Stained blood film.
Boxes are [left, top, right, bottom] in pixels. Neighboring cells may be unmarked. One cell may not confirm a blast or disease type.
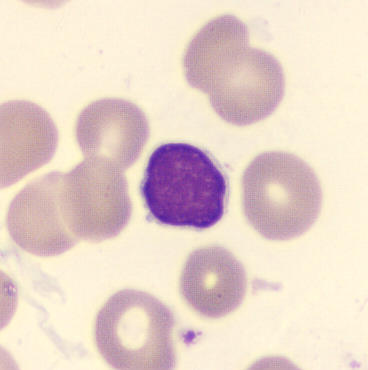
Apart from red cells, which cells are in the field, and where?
Follicular lymphoma cell: [139, 138, 231, 232]